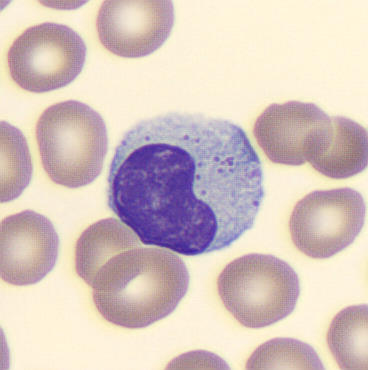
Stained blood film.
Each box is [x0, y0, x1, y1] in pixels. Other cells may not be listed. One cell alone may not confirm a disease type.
Large granular lymphocyte: [105, 105, 267, 259]